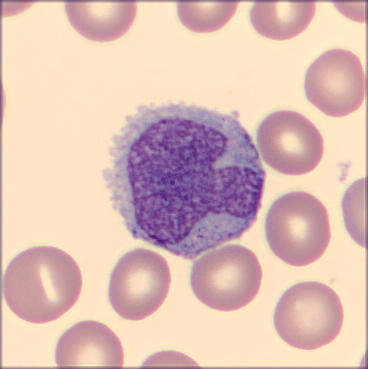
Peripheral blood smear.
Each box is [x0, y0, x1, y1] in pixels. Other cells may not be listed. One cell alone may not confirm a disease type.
Monocyte: [104, 100, 267, 259]